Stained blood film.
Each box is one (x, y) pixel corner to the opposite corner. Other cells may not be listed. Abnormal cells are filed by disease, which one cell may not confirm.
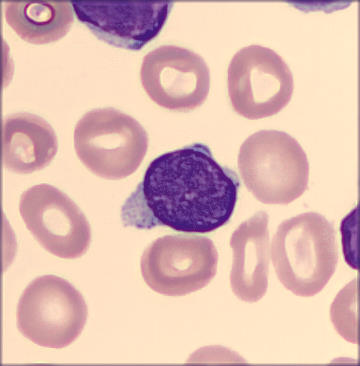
(122, 140) to (240, 234): chronic lymphocytic leukemia cell